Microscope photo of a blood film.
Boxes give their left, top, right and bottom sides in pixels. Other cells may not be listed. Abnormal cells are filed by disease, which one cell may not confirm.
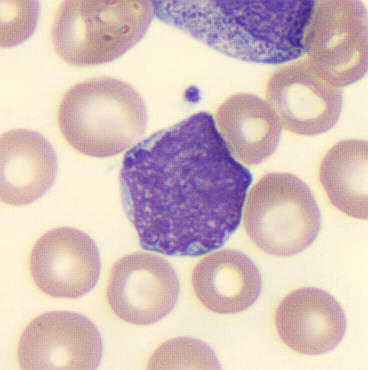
Lymphoblast: left=115, top=108, right=255, bottom=260